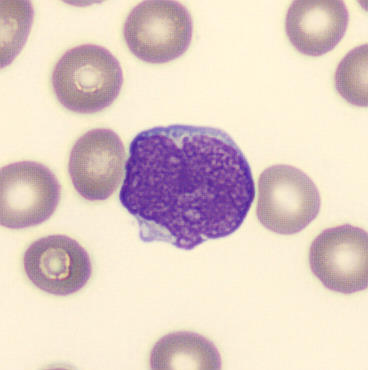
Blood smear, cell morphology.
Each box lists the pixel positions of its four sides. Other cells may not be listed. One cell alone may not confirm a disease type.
Lymphoblast: left=115, top=119, right=258, bottom=252